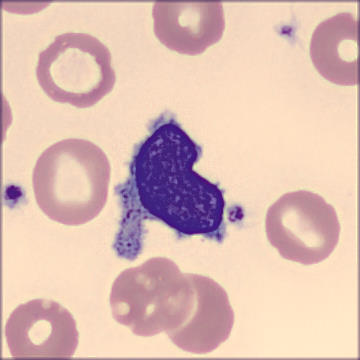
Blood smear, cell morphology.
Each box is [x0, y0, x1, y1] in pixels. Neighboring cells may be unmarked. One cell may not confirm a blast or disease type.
[121, 111, 226, 242]: large granular lymphocyte